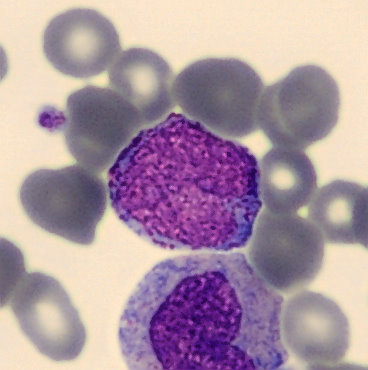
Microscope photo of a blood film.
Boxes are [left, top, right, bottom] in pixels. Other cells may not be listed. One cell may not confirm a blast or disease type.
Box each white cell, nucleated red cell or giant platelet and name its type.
Undifferentiated blast: [106, 110, 262, 254]
Monocyte: [114, 245, 290, 369]